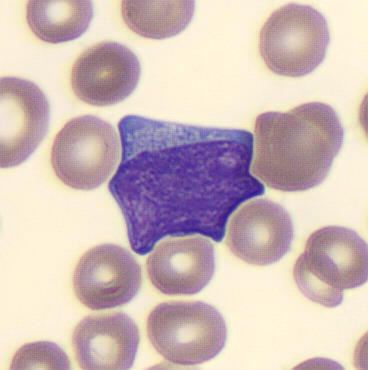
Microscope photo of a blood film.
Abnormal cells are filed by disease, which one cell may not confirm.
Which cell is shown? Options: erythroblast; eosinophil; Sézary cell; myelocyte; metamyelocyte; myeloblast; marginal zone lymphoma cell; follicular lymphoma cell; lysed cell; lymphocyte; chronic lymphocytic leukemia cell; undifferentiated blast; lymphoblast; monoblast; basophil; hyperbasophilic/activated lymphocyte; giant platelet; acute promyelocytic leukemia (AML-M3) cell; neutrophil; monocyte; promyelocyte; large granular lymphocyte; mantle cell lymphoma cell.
This is an undifferentiated blast.